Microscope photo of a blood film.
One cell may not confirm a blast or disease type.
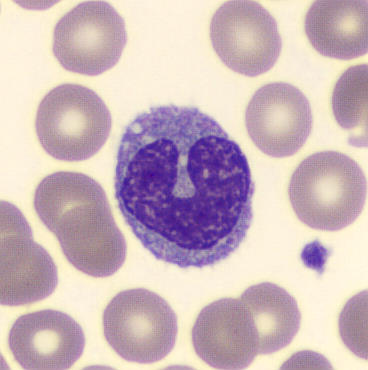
Cell type: monocyte.